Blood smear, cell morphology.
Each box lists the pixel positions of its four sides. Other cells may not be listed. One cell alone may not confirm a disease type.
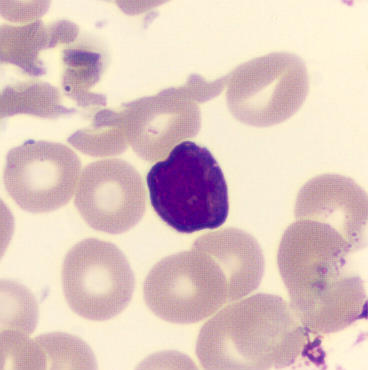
Follicular lymphoma cell: left=145, top=139, right=232, bottom=234